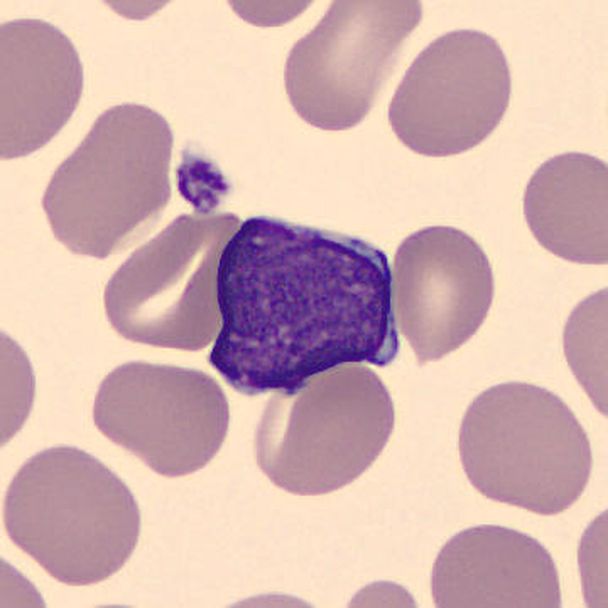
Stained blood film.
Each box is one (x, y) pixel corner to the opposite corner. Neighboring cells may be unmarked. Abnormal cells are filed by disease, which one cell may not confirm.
Chronic lymphocytic leukemia cell: (211, 213) to (397, 396)